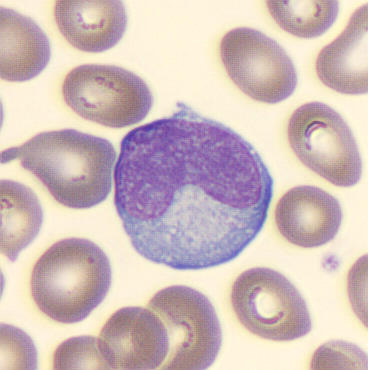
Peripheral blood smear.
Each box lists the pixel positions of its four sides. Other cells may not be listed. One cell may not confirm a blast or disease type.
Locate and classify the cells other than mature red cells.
Hyperbasophilic/activated lymphocyte: left=109, top=101, right=277, bottom=275